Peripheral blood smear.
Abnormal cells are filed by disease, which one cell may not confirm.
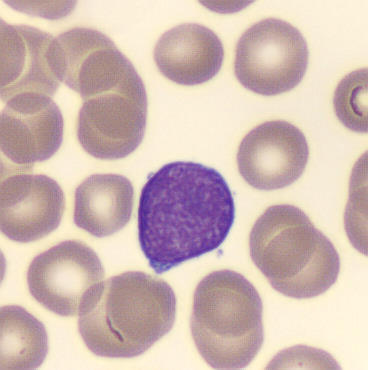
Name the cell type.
The cell is a lymphoblast.